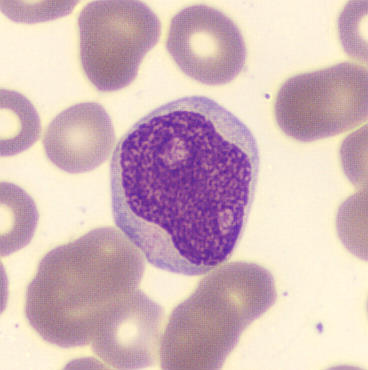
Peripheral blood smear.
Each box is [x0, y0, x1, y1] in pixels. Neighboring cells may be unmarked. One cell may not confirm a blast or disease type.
[107, 95, 263, 277]: myeloblast